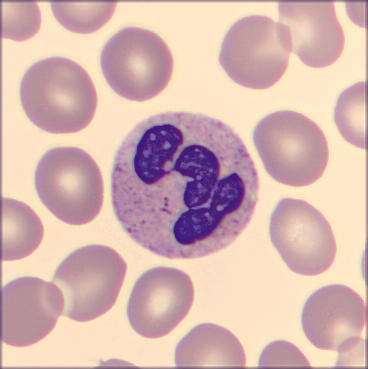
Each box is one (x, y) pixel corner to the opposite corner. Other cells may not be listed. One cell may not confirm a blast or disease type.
Peripheral blood smear.
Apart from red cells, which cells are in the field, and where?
Neutrophil: (110, 107) to (260, 258)